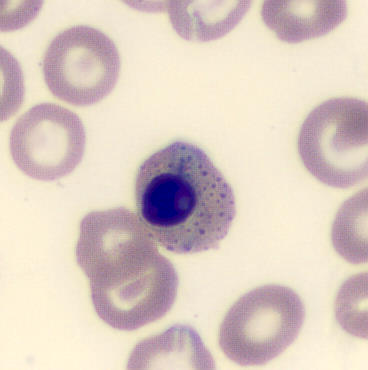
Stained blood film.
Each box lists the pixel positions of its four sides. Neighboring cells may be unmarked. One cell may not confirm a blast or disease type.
left=134, top=137, right=237, bottom=256: erythroblast